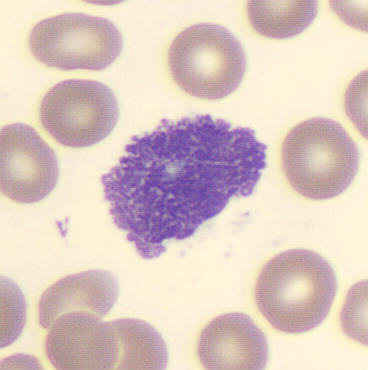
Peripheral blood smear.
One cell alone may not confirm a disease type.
The cell is a lysed cell.